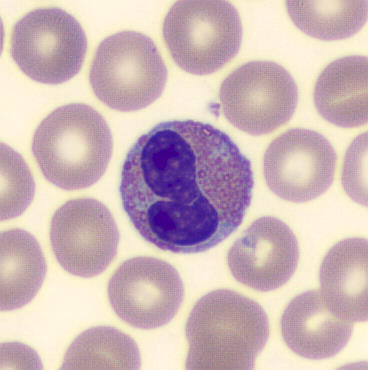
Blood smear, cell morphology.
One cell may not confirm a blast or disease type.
Cell type: eosinophil.